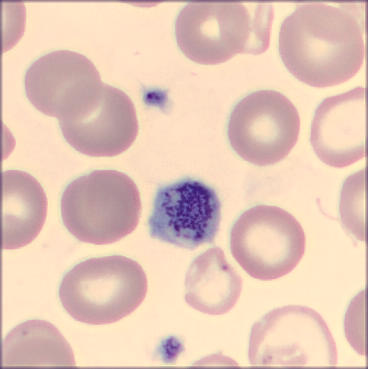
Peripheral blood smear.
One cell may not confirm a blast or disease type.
The cell is a giant platelet.